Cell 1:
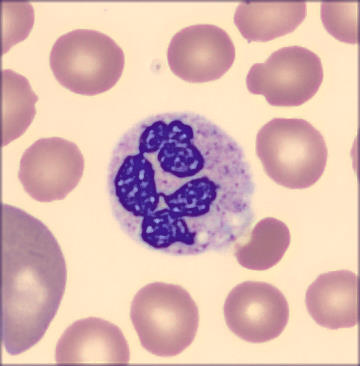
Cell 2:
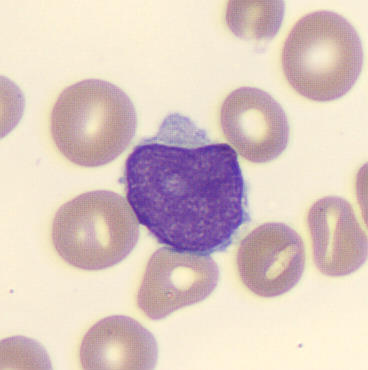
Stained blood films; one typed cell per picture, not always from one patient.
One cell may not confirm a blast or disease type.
Cell 1: neutrophil
Cell 2: mantle cell lymphoma cell